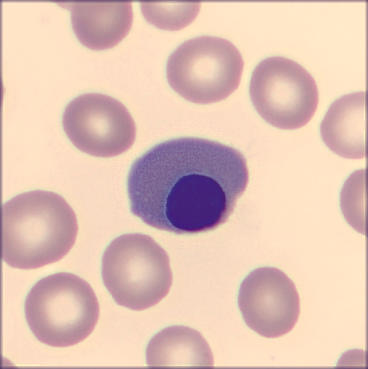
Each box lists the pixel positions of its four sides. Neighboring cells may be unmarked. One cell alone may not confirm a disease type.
Blood smear, cell morphology.
Erythroblast: left=125, top=133, right=248, bottom=234